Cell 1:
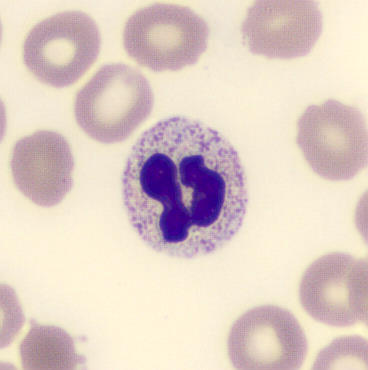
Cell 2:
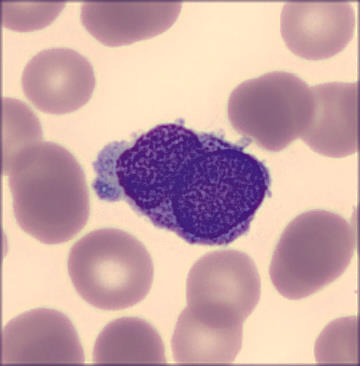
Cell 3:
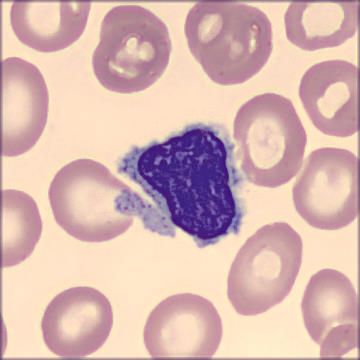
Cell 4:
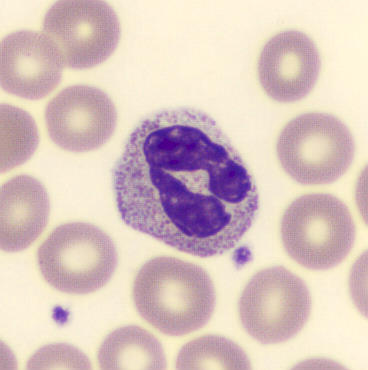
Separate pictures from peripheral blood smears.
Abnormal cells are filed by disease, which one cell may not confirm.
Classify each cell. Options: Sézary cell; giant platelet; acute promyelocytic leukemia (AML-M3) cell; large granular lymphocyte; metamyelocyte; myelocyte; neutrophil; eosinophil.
Cell 1: neutrophil
Cell 2: acute promyelocytic leukemia (AML-M3) cell
Cell 3: large granular lymphocyte
Cell 4: neutrophil